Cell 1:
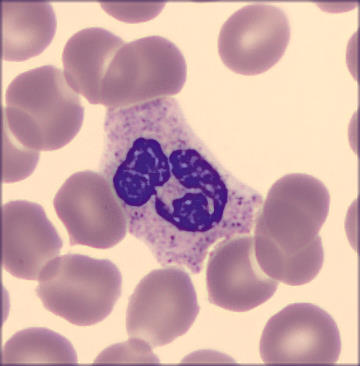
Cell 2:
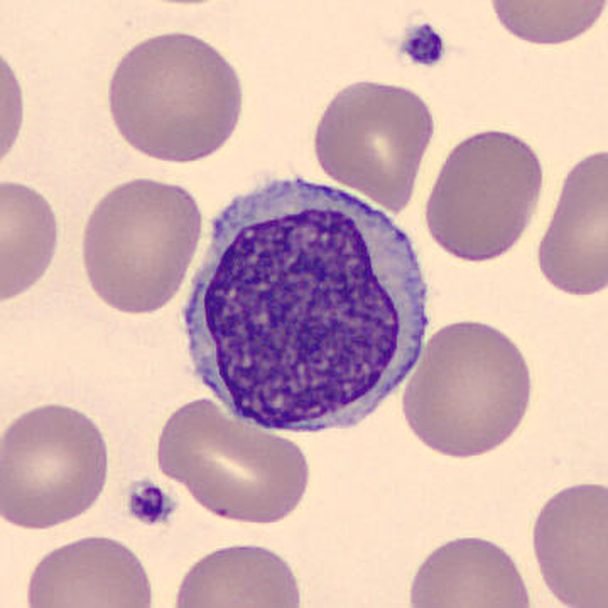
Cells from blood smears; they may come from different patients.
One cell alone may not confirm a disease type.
Cell 1: neutrophil
Cell 2: marginal zone lymphoma cell